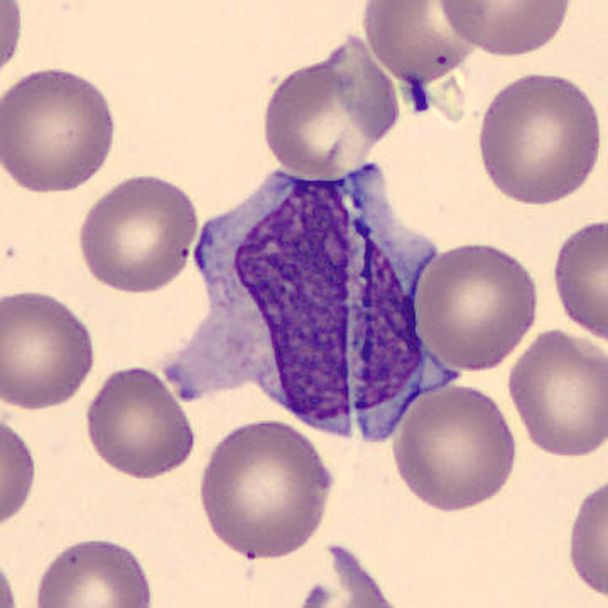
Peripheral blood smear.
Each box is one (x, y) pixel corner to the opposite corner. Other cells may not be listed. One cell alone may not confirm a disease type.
Hyperbasophilic/activated lymphocyte: (179, 161) to (442, 444)